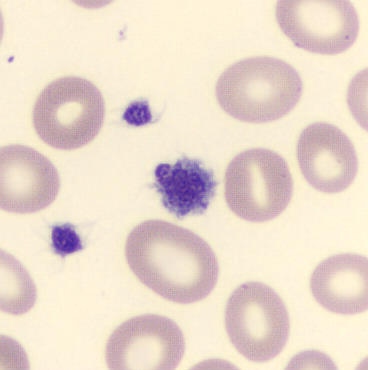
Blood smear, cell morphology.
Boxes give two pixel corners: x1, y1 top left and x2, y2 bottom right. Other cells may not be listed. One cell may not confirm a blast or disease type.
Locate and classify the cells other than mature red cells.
Giant platelet: x1=148 y1=156 x2=218 y2=219